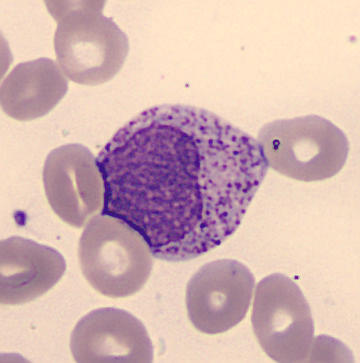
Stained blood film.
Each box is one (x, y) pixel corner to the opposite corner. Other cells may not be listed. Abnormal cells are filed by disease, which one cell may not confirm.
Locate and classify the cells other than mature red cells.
Myelocyte: (91, 101) to (268, 263)